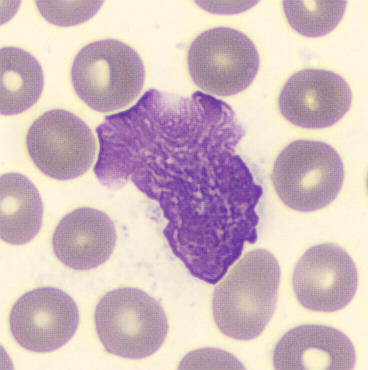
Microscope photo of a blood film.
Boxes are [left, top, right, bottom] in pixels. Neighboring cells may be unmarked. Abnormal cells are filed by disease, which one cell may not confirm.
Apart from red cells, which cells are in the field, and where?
Lysed cell: [93, 85, 264, 288]